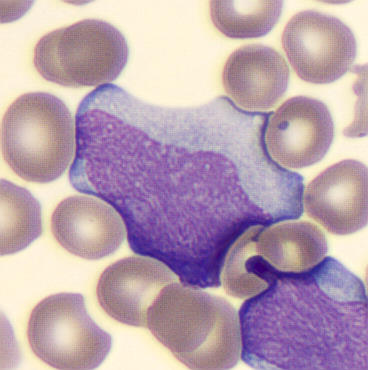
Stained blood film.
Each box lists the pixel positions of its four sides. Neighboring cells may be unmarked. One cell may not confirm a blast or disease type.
Myeloblast: left=68, top=85, right=303, bottom=291
Myeloblast: left=232, top=246, right=353, bottom=370